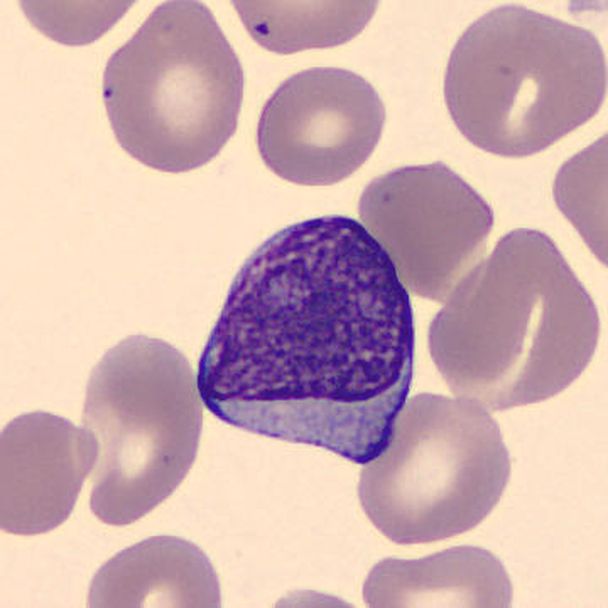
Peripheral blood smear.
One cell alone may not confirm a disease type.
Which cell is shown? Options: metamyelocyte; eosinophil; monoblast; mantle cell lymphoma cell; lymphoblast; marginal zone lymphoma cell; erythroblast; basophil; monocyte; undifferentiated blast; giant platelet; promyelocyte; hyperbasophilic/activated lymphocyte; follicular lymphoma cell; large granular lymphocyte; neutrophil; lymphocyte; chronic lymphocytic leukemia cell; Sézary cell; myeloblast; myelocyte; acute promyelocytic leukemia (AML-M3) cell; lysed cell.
Myeloblast.